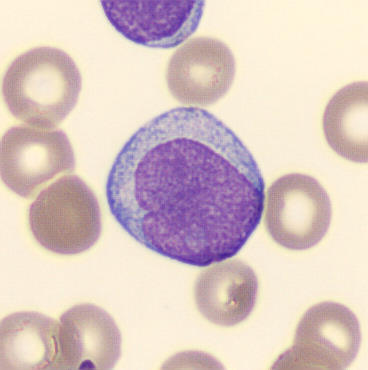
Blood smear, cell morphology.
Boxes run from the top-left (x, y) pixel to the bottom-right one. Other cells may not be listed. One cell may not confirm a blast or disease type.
Monoblast: (102, 105) to (269, 268)